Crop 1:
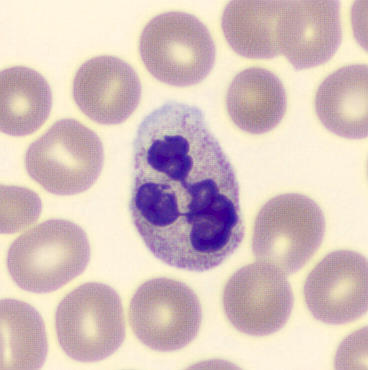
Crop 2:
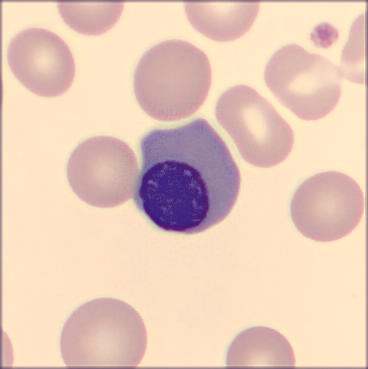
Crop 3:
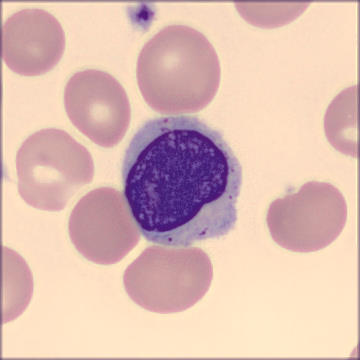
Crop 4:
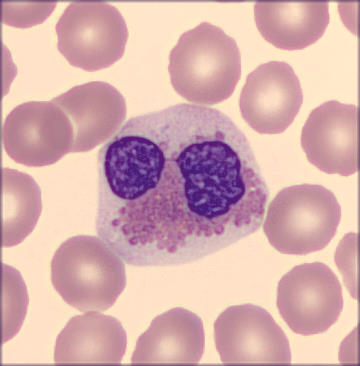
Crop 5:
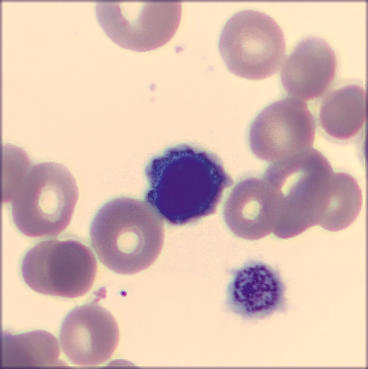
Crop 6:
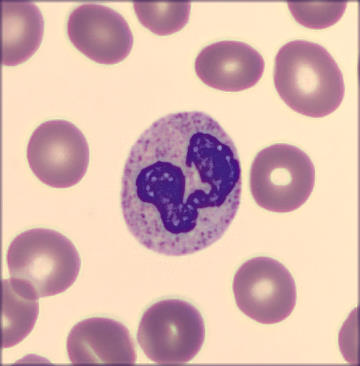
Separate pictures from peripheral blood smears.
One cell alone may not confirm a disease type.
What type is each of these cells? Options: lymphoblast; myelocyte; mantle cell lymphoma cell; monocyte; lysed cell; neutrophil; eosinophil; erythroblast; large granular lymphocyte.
Crop 1: neutrophil
Crop 2: erythroblast
Crop 3: large granular lymphocyte
Crop 4: eosinophil
Crop 5: erythroblast
Crop 6: neutrophil